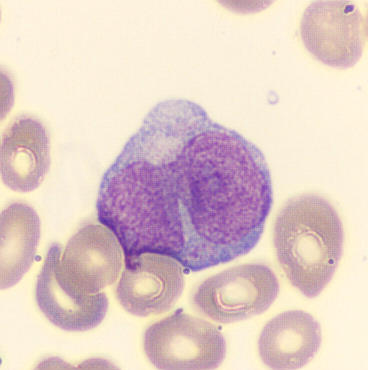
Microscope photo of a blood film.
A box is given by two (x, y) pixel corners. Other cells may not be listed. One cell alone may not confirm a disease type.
(90, 99)-(276, 278): acute promyelocytic leukemia (AML-M3) cell